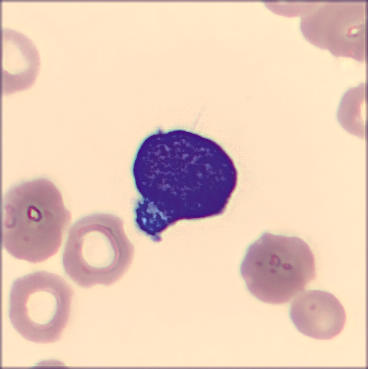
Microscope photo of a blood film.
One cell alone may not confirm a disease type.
Lymphoblast.